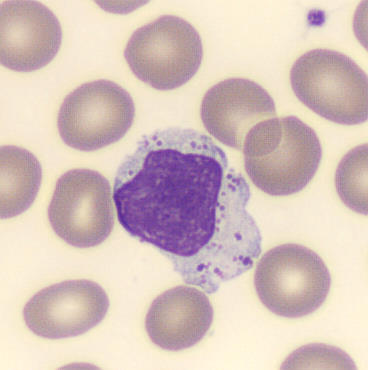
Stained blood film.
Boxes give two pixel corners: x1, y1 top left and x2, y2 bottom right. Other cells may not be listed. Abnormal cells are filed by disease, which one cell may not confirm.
Large granular lymphocyte: x1=108 y1=124 x2=257 y2=295